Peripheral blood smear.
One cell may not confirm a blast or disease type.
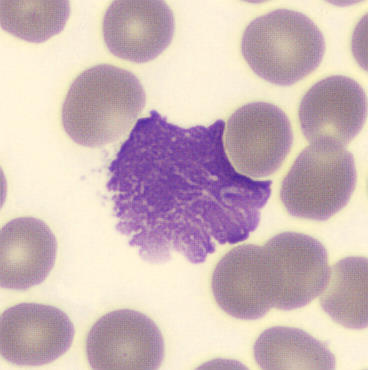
Classified as a lysed cell.